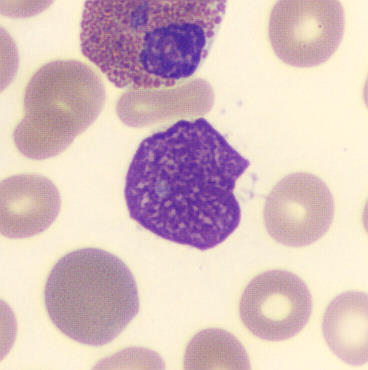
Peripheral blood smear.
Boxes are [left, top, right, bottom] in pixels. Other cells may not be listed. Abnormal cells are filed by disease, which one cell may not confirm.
Mantle cell lymphoma cell: [122, 116, 251, 252]